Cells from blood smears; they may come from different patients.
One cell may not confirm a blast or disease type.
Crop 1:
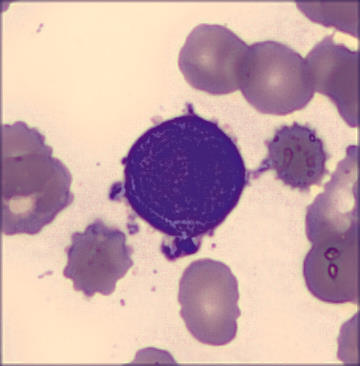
Acute promyelocytic leukemia (AML-M3) cell.
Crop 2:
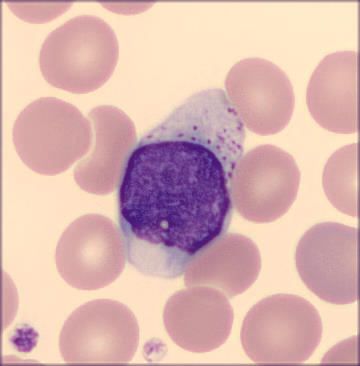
Large granular lymphocyte.
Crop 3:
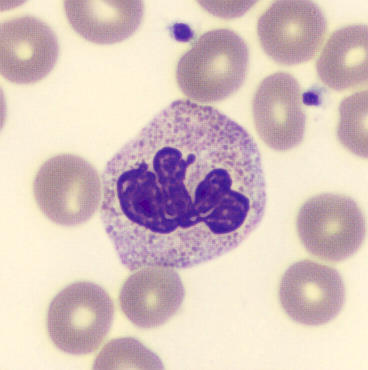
Neutrophil.
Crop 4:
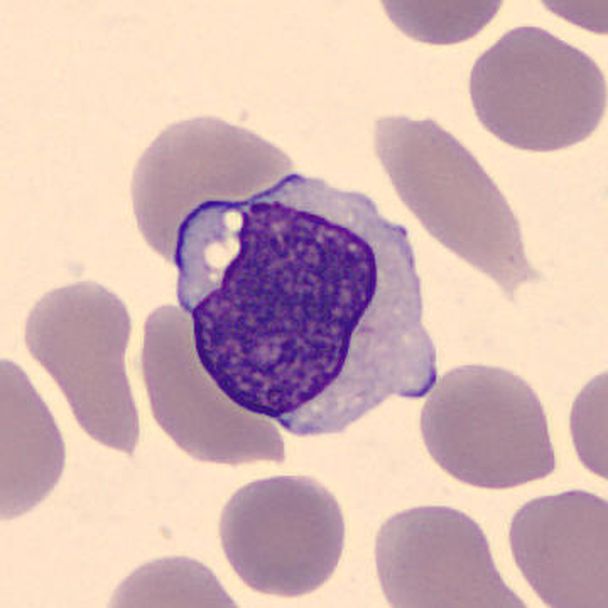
Marginal zone lymphoma cell.
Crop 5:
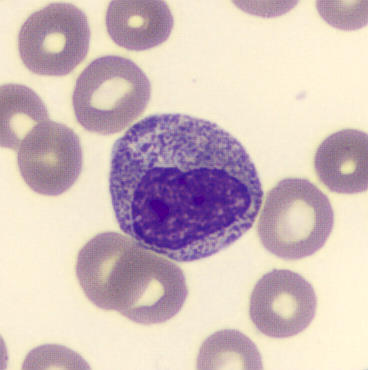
Myelocyte.
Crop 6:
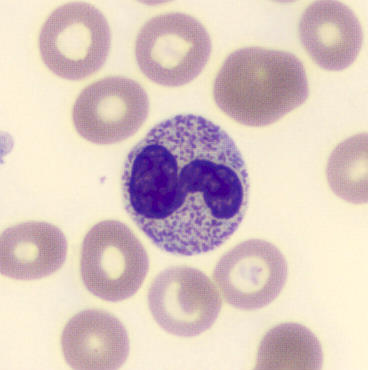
Neutrophil.